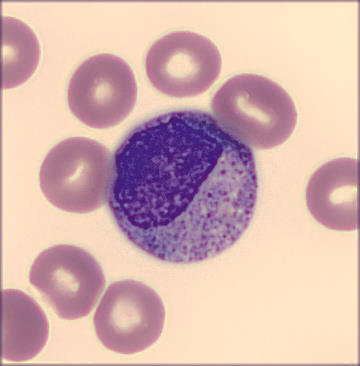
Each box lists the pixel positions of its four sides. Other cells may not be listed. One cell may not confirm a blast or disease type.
Peripheral blood smear.
left=102, top=107, right=259, bottom=265: myelocyte